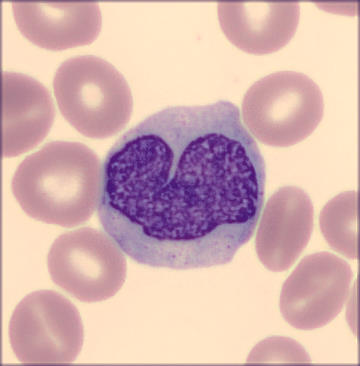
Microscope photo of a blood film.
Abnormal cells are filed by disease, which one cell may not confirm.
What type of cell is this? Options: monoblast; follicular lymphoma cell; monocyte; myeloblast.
Monocyte.